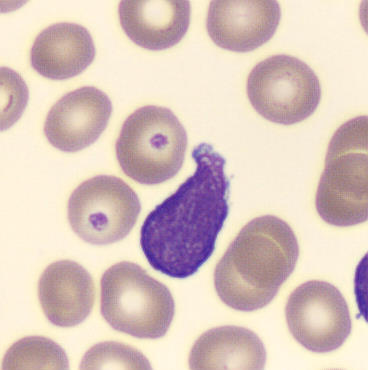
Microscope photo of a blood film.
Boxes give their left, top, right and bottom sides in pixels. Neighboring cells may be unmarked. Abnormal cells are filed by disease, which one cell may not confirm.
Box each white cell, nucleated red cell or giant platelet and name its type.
Lymphoblast: left=137, top=140, right=232, bottom=281